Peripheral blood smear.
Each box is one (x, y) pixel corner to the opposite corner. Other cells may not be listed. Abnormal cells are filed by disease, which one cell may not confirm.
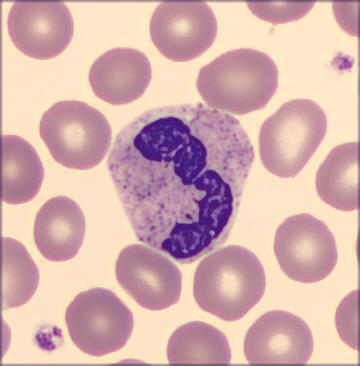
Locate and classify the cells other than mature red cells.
Neutrophil: (106, 100) to (252, 263)